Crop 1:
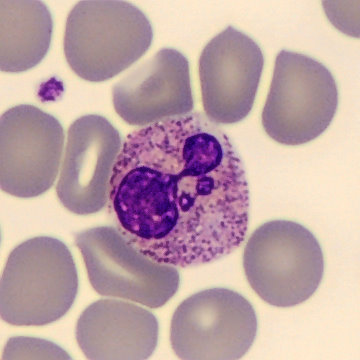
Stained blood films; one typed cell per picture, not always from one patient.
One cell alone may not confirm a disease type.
Neutrophil.
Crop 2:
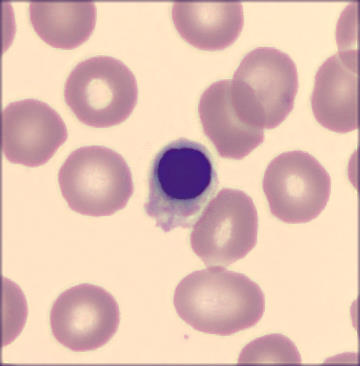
Erythroblast.
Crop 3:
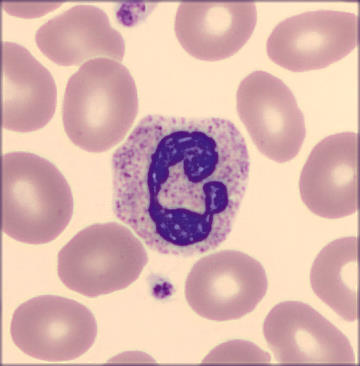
Neutrophil.
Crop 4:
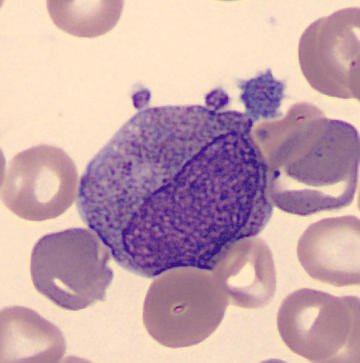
Monocyte.
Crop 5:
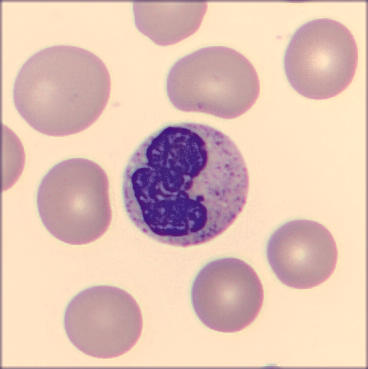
Neutrophil.
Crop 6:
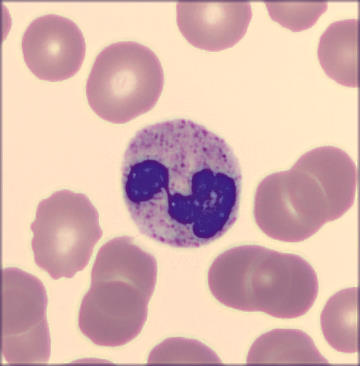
Neutrophil.
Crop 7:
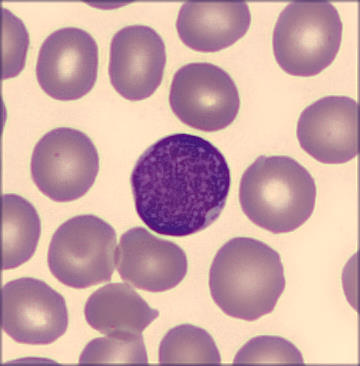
Follicular lymphoma cell.
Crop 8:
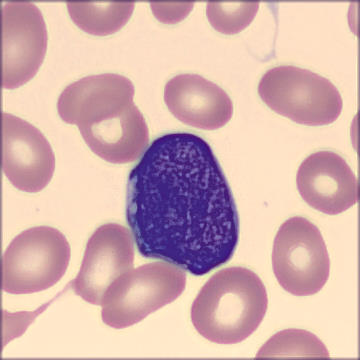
Undifferentiated blast.